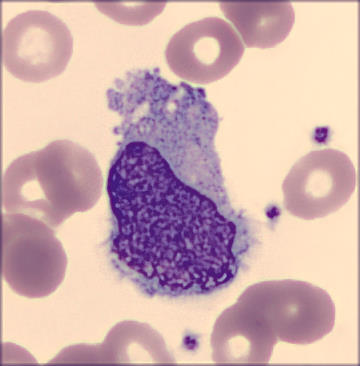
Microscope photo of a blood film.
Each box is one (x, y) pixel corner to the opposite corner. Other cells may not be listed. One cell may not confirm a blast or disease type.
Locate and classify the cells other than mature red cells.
Monocyte: (101, 64) to (251, 305)